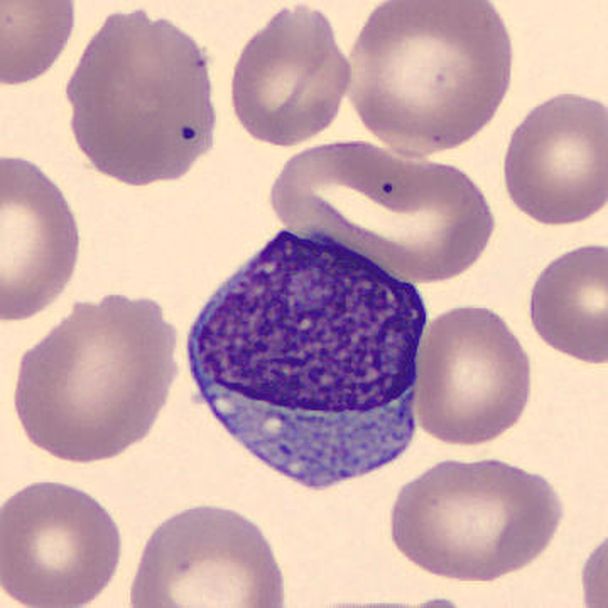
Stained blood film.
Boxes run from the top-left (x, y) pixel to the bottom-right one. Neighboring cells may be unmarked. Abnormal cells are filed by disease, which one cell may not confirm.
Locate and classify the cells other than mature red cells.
Myeloblast: (183, 225) to (429, 489)